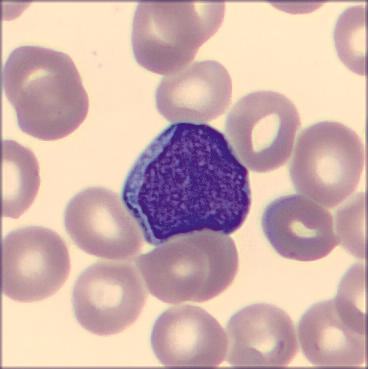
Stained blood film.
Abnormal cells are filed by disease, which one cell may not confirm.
Classified as an undifferentiated blast.